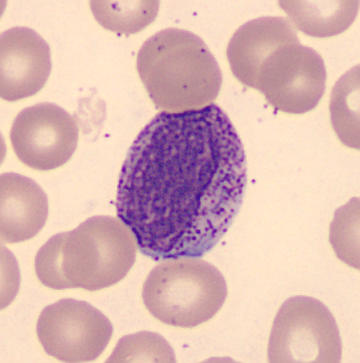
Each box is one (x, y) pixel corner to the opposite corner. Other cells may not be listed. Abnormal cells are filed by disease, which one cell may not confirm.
Peripheral blood smear.
Myelocyte: (113, 102) to (251, 260)